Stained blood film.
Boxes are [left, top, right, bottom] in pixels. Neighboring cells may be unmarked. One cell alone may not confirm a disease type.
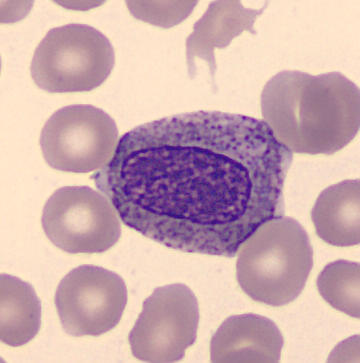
Myelocyte: [105, 105, 290, 258]